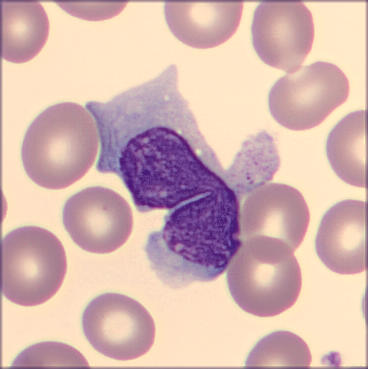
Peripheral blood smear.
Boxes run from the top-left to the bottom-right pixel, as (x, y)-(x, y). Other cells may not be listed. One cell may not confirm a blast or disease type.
Monocyte: (89, 64)-(240, 284)